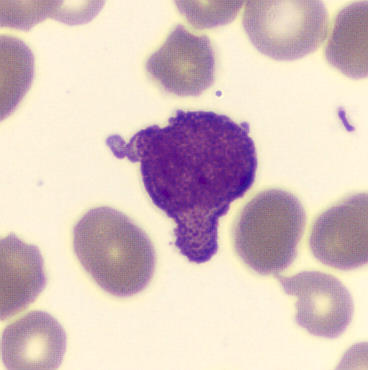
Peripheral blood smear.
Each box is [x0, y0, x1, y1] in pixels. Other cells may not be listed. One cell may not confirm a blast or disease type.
[131, 103, 259, 261]: acute promyelocytic leukemia (AML-M3) cell